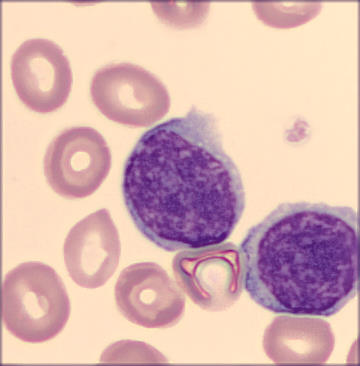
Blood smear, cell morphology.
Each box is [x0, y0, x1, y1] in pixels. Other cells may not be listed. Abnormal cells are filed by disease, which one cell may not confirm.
Chronic lymphocytic leukemia cell: [120, 109, 245, 254]
Chronic lymphocytic leukemia cell: [240, 198, 357, 318]